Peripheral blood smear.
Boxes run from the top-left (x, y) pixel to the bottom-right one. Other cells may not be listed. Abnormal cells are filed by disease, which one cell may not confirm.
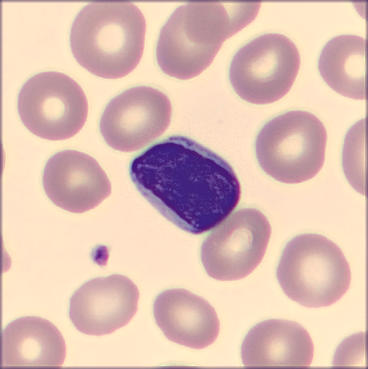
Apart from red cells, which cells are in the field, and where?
Chronic lymphocytic leukemia cell: (128, 133) to (241, 235)